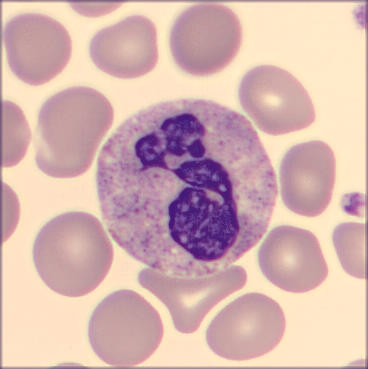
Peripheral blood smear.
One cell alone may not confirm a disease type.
Classified as a neutrophil.